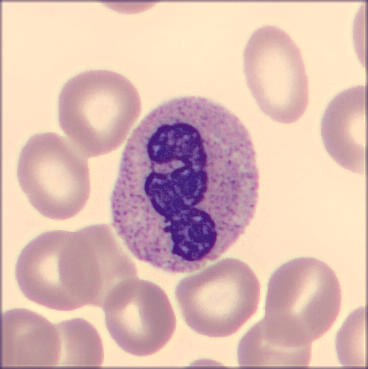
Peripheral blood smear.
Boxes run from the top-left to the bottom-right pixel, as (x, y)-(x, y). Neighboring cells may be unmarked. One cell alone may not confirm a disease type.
Neutrophil: (109, 97)-(260, 275)